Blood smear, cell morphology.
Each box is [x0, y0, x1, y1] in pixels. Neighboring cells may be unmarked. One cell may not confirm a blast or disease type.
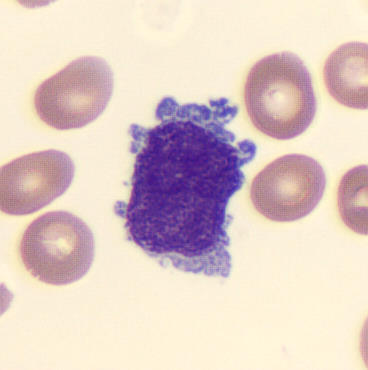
[121, 94, 252, 278]: undifferentiated blast